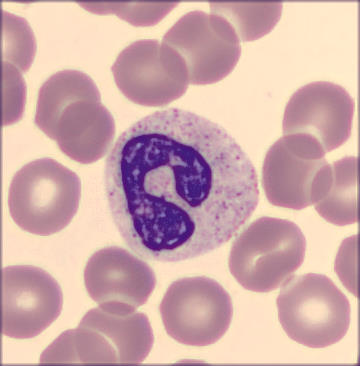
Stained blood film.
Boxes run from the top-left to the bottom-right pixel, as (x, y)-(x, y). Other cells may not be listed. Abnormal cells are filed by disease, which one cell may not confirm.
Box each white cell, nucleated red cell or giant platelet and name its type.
Neutrophil: (103, 107)-(258, 263)